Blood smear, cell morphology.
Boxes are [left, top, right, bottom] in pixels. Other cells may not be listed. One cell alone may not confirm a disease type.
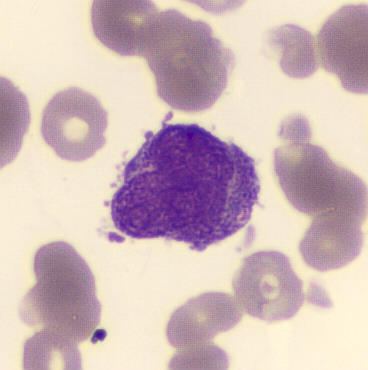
Acute promyelocytic leukemia (AML-M3) cell: [107, 121, 261, 252]